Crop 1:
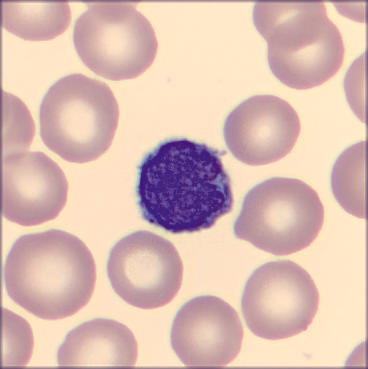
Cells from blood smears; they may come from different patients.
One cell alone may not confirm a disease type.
Lymphocyte.
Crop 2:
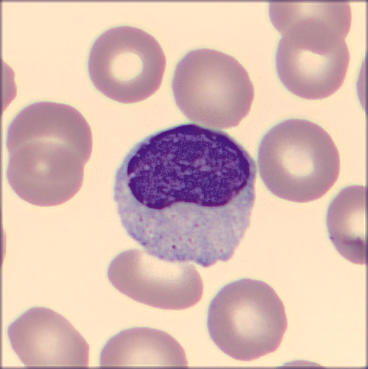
Large granular lymphocyte.
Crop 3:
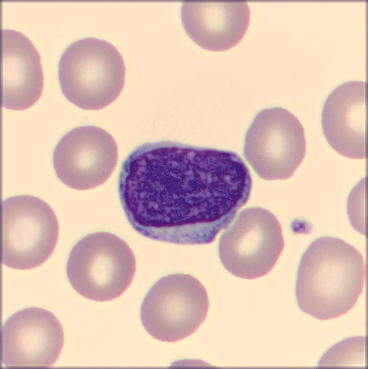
Chronic lymphocytic leukemia cell.
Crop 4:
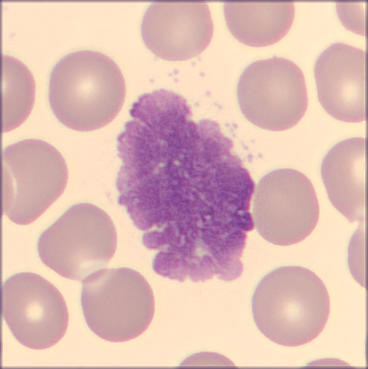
Lysed cell.
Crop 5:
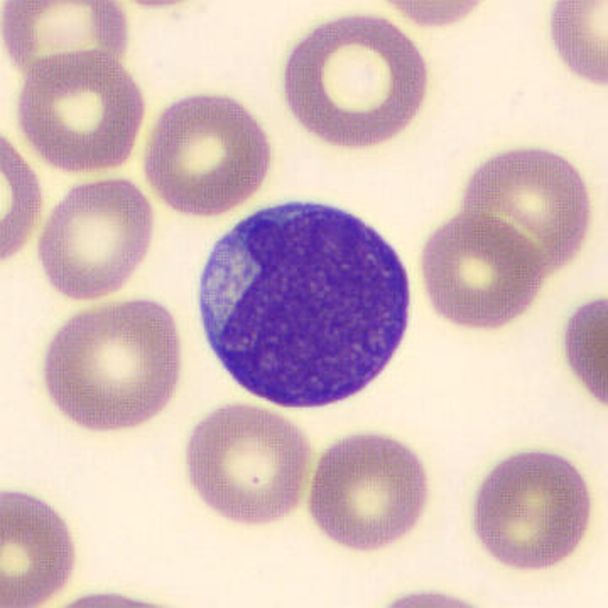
Myeloblast.
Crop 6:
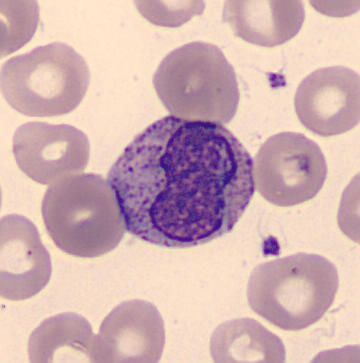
Metamyelocyte.